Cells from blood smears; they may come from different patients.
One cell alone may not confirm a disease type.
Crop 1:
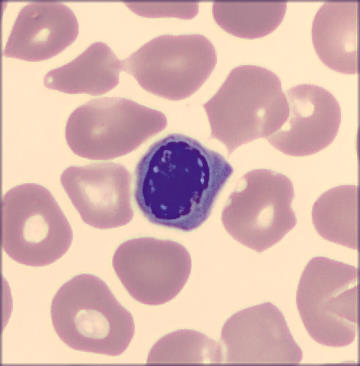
Erythroblast.
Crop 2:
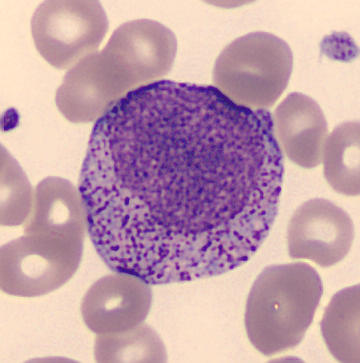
Promyelocyte.
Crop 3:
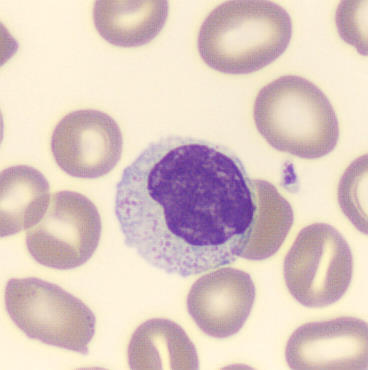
Large granular lymphocyte.
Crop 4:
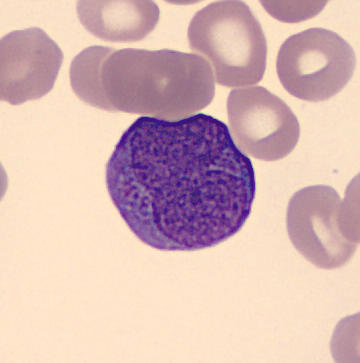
Acute promyelocytic leukemia (AML-M3) cell.
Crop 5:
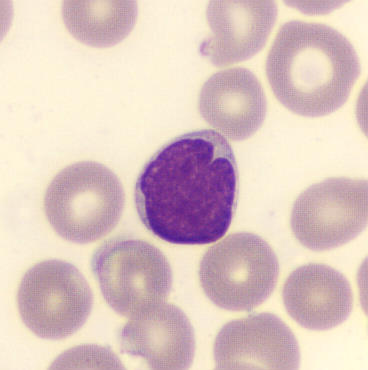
Mantle cell lymphoma cell.
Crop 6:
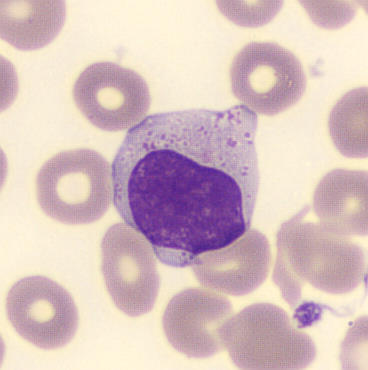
Large granular lymphocyte.
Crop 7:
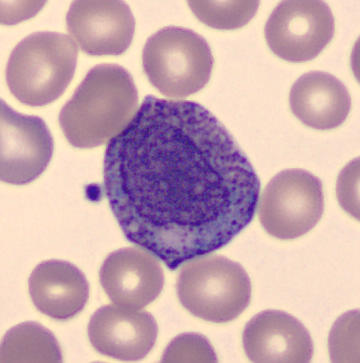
Promyelocyte.
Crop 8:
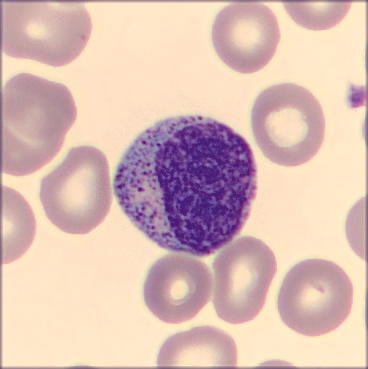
Myelocyte.